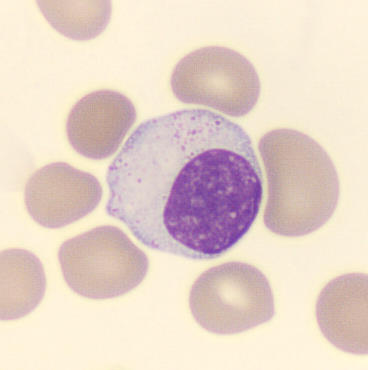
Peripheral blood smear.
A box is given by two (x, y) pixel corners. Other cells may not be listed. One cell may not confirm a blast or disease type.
(105, 105)-(267, 261): large granular lymphocyte